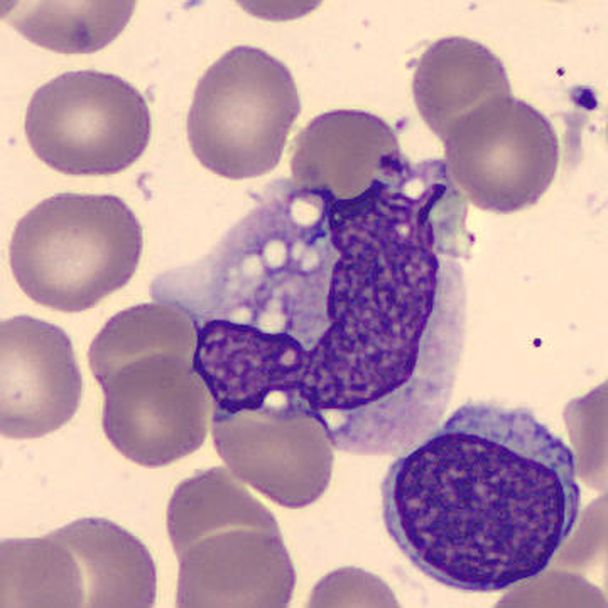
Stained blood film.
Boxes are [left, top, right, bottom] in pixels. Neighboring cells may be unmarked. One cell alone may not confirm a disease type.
Monocyte: [176, 120, 469, 470]